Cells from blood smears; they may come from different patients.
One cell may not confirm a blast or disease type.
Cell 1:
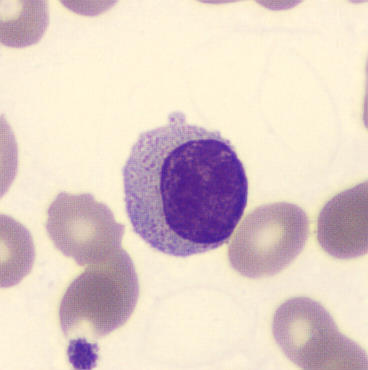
Lymphocyte.
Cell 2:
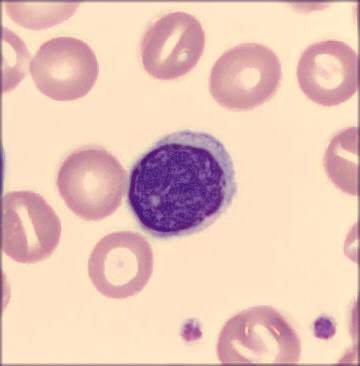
Chronic lymphocytic leukemia cell.
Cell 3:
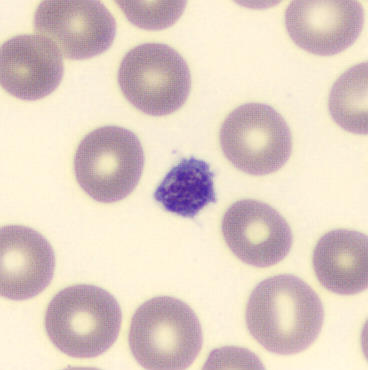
Giant platelet.
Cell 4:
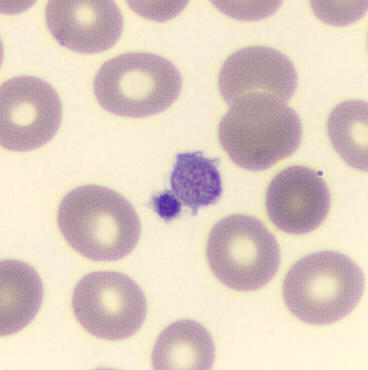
Giant platelet.
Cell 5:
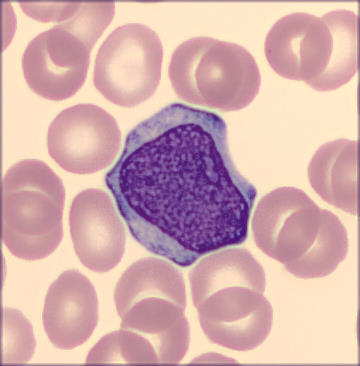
Monocyte.
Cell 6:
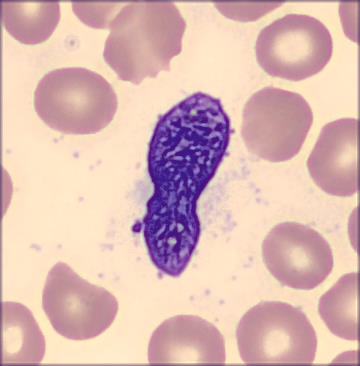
Lysed cell.
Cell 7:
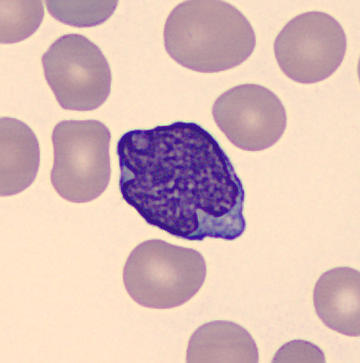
Mantle cell lymphoma cell.
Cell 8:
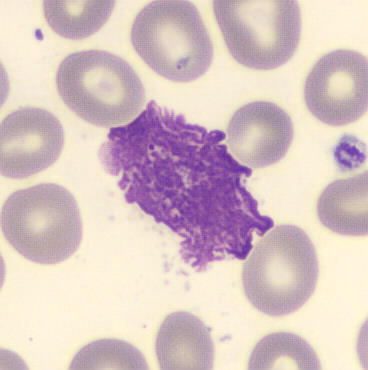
Lysed cell.